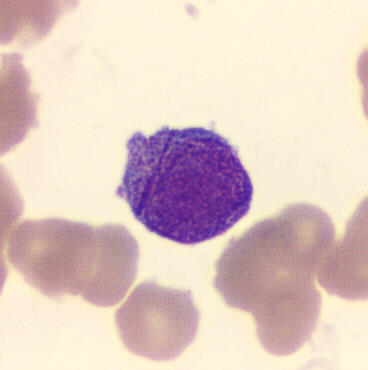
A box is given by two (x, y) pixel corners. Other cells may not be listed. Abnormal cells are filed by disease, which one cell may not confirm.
Stained blood film.
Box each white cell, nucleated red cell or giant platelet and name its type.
Acute promyelocytic leukemia (AML-M3) cell: (117, 120)-(256, 248)